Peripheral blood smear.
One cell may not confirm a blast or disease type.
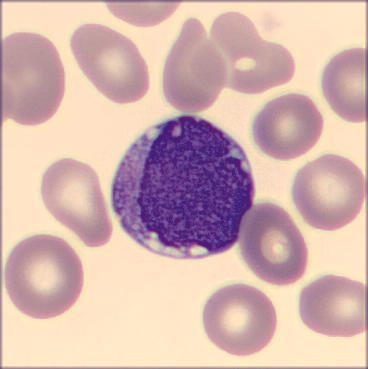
Acute promyelocytic leukemia (AML-M3) cell.